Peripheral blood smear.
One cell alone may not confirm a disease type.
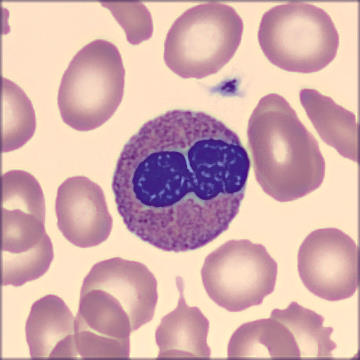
Eosinophil.